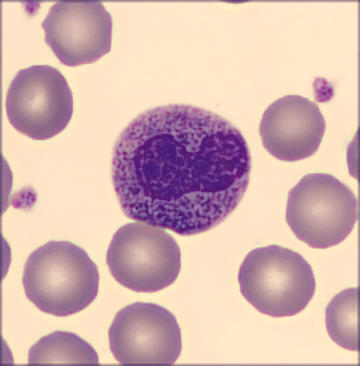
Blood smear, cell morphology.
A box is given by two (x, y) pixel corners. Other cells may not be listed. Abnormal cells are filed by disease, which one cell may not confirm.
(108, 102)-(252, 239): metamyelocyte